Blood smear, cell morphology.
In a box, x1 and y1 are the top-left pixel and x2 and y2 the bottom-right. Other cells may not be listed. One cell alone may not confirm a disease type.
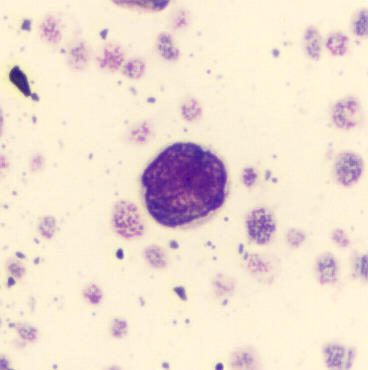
Sézary cell: x1=138 y1=139 x2=231 y2=230